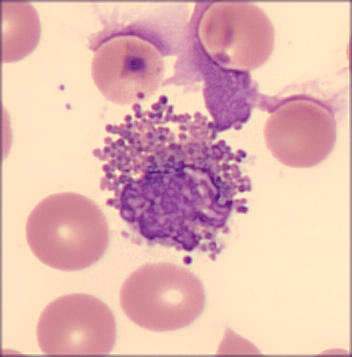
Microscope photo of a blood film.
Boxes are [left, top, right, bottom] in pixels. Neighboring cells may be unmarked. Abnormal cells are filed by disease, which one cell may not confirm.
Eosinophil: [93, 95, 252, 256]